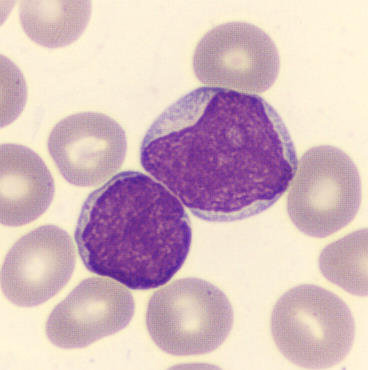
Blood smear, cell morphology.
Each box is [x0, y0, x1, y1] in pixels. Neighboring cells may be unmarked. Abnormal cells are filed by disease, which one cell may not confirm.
Mantle cell lymphoma cell: [67, 168, 185, 289]
Marginal zone lymphoma cell: [146, 79, 301, 219]